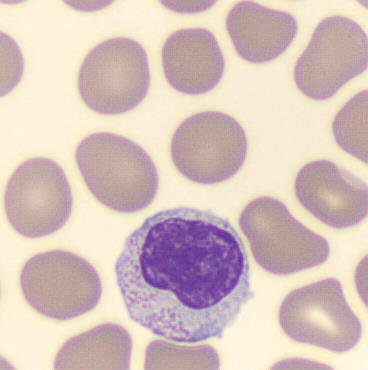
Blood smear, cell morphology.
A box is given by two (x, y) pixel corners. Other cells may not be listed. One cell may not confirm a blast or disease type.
Large granular lymphocyte: (112, 201)-(253, 345)